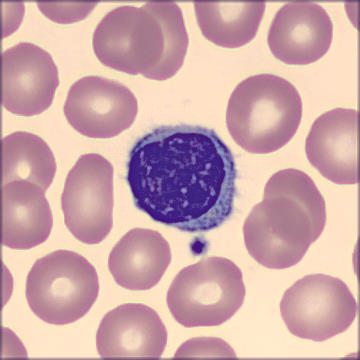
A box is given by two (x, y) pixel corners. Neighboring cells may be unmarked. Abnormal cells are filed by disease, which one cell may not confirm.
Microscope photo of a blood film.
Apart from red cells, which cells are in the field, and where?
Large granular lymphocyte: (126, 120)-(238, 233)